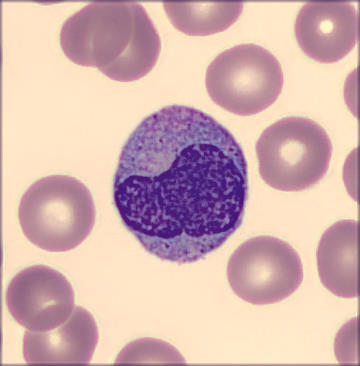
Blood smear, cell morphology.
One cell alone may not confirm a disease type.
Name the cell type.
Monocyte.